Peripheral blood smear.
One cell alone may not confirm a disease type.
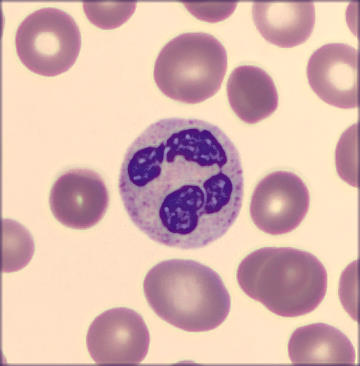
This is a neutrophil.